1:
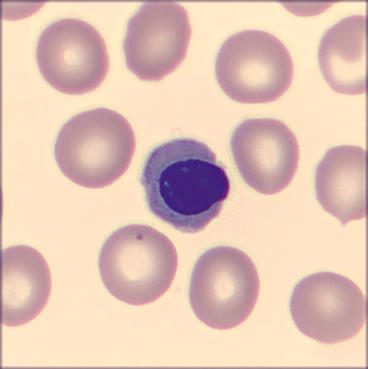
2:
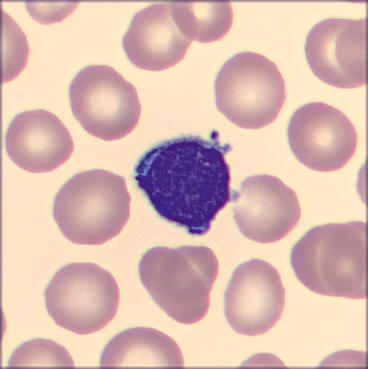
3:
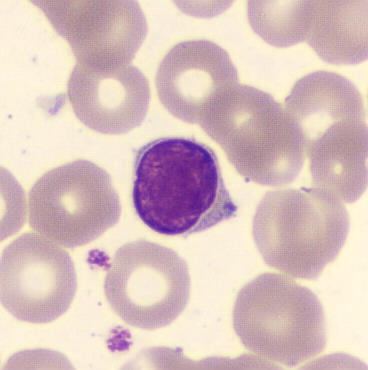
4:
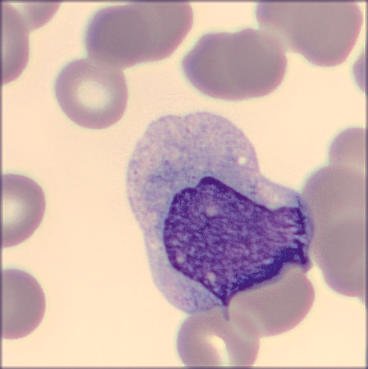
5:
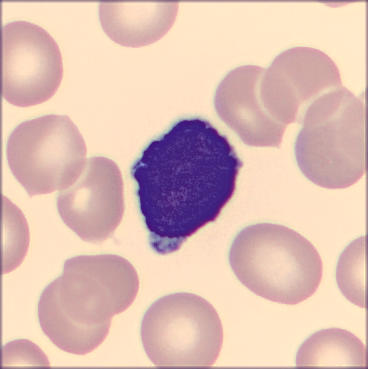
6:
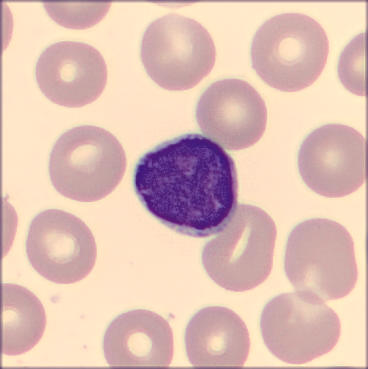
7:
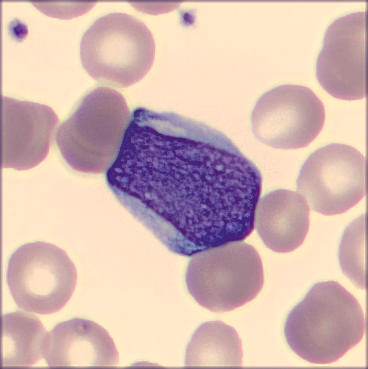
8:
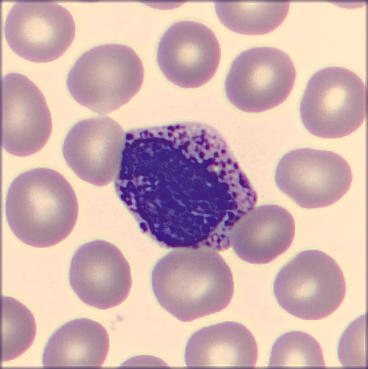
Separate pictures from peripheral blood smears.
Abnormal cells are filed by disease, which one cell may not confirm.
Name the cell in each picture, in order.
1: erythroblast
2: lymphocyte
3: Sézary cell
4: monocyte
5: Sézary cell
6: chronic lymphocytic leukemia cell
7: myeloblast
8: basophil